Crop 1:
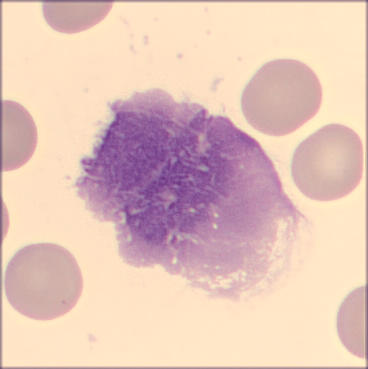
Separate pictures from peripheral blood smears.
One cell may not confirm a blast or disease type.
Lysed cell.
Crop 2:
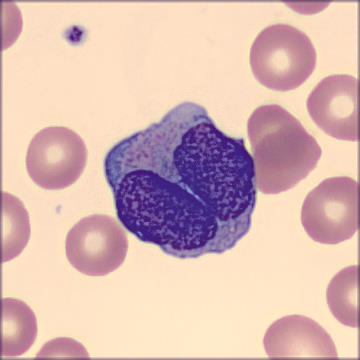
Acute promyelocytic leukemia (AML-M3) cell.